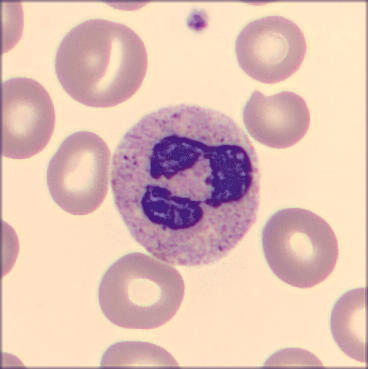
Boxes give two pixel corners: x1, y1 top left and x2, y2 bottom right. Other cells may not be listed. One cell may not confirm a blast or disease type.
Microscope photo of a blood film.
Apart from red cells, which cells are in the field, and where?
Neutrophil: x1=110 y1=103 x2=261 y2=267